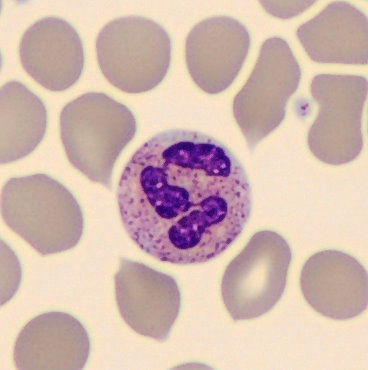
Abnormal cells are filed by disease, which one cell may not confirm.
Peripheral blood smear.
Neutrophil.